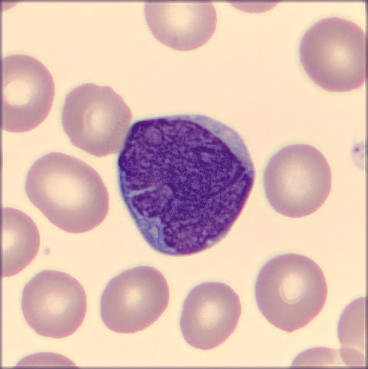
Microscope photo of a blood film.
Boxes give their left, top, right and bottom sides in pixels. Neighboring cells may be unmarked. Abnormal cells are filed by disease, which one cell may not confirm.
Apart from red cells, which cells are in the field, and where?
Lymphoblast: left=114, top=112, right=256, bottom=259